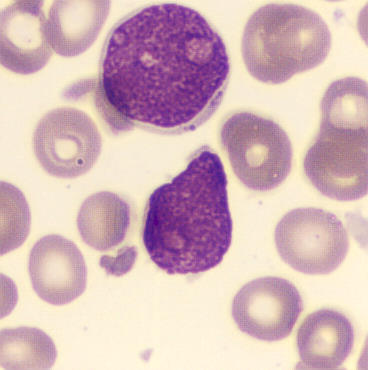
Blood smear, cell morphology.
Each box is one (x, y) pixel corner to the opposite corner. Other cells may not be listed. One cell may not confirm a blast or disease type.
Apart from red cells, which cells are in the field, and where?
Lymphoblast: (95, 0) to (231, 140)
Lymphoblast: (141, 146) to (235, 279)